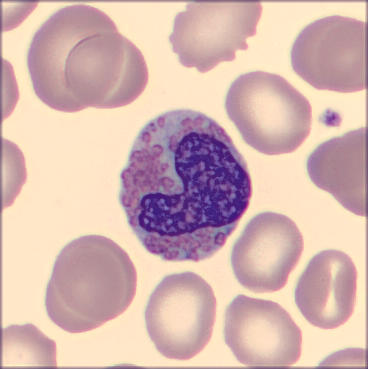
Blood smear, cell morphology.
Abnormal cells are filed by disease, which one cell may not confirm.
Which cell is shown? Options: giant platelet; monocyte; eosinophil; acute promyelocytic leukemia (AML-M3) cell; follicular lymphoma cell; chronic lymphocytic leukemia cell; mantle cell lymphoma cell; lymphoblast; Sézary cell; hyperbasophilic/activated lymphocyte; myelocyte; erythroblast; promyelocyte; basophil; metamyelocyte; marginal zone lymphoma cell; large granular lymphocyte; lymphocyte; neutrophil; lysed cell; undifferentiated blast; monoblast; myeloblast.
The cell is an eosinophil.